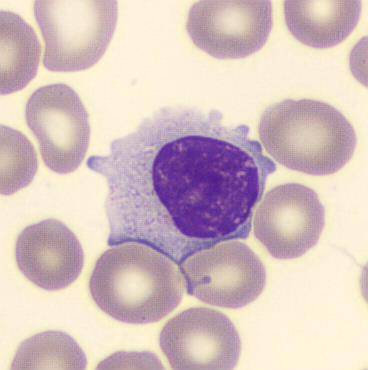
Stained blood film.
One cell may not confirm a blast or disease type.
Hyperbasophilic/activated lymphocyte.